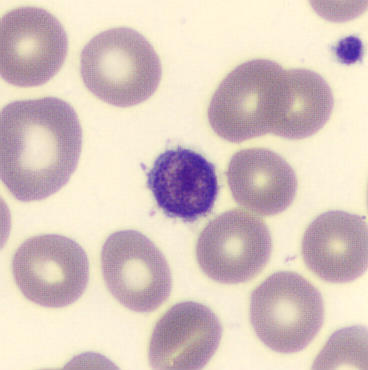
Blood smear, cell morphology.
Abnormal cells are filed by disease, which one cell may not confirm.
This is a giant platelet.